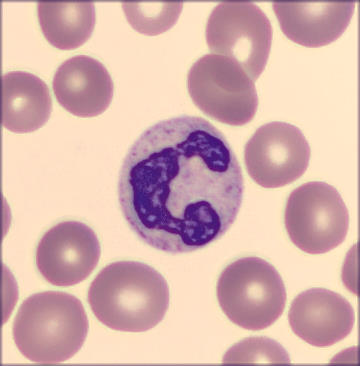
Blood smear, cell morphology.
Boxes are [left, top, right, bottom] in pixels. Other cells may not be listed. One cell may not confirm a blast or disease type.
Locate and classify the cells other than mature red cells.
Neutrophil: [117, 115, 245, 255]